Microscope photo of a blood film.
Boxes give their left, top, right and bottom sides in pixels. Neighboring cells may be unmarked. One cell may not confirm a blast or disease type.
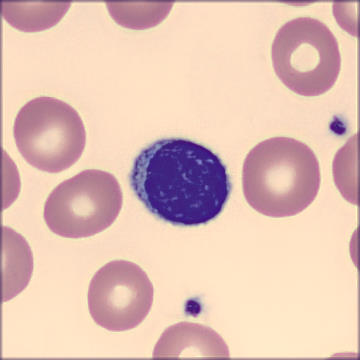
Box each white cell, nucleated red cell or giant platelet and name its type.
Chronic lymphocytic leukemia cell: left=129, top=133, right=232, bottom=226